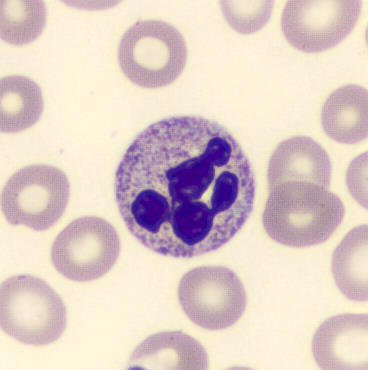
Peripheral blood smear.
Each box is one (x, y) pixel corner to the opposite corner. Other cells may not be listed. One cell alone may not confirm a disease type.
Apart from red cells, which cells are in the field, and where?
Neutrophil: (112, 112) to (260, 262)